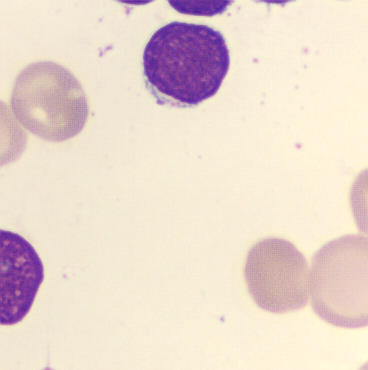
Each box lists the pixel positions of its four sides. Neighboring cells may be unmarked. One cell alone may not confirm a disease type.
Microscope photo of a blood film.
Follicular lymphoma cell: left=139, top=18, right=233, bottom=111